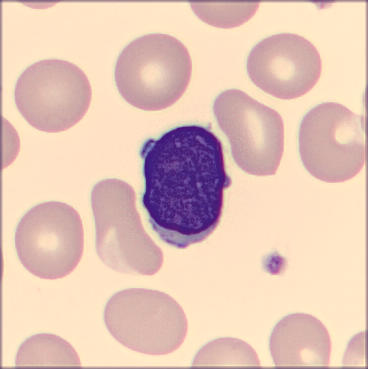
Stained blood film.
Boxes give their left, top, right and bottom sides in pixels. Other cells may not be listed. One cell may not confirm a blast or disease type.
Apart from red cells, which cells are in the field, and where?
Sézary cell: left=136, top=122, right=229, bottom=248